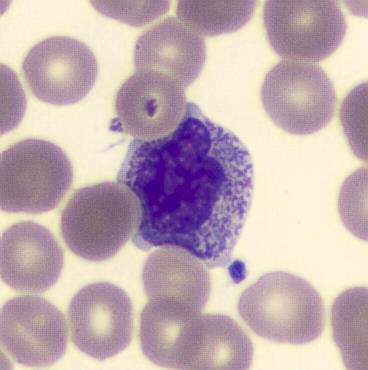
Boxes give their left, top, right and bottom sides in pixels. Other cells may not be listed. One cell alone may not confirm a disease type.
Blood smear, cell morphology.
Myelocyte: left=116, top=102, right=259, bottom=270